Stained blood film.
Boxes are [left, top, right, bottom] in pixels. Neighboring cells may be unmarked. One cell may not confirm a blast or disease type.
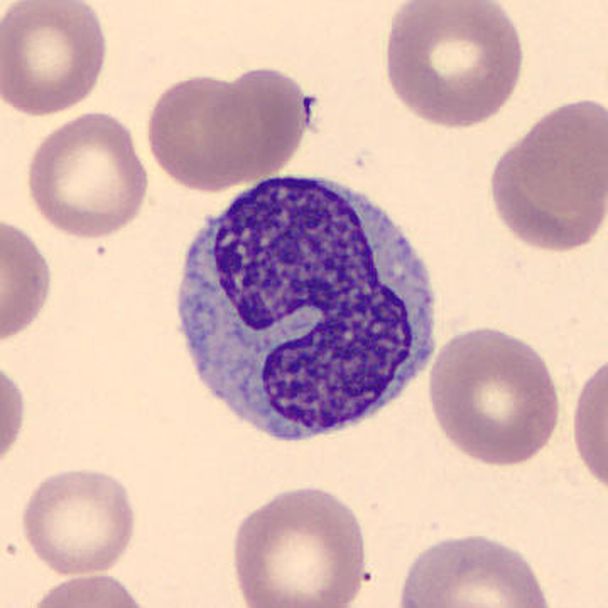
Monocyte: [155, 177, 451, 413]